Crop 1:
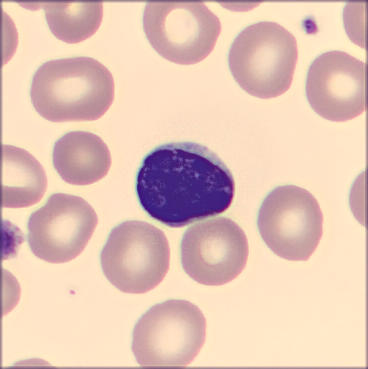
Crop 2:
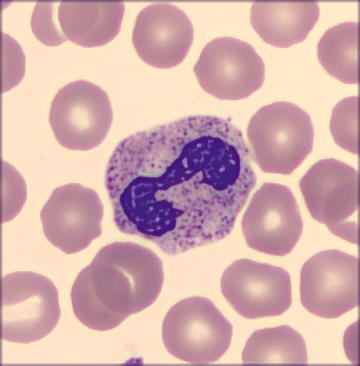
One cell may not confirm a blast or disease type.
Stained blood films; one typed cell per picture, not always from one patient.
Crop 1: chronic lymphocytic leukemia cell
Crop 2: neutrophil